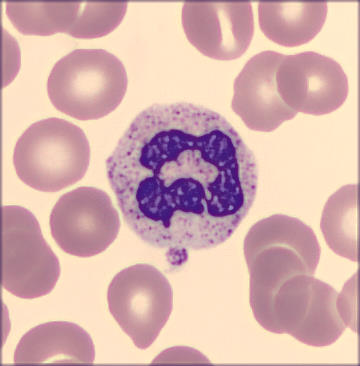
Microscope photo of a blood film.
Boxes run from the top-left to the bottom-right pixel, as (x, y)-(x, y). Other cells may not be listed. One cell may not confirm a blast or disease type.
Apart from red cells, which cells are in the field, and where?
Neutrophil: (105, 99)-(259, 251)